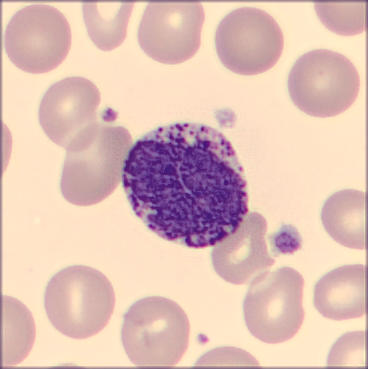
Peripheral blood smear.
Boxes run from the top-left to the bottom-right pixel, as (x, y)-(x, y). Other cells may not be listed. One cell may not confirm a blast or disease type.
Basophil: (120, 119)-(249, 248)